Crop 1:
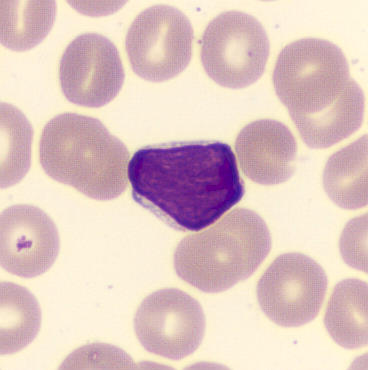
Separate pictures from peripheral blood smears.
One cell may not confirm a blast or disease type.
Follicular lymphoma cell.
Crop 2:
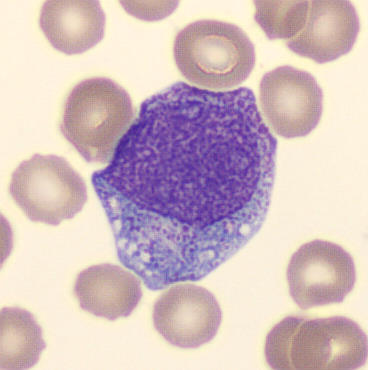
Promyelocyte.
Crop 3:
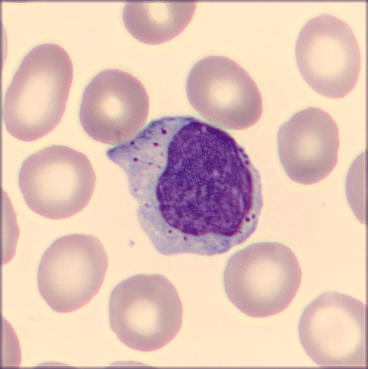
Large granular lymphocyte.